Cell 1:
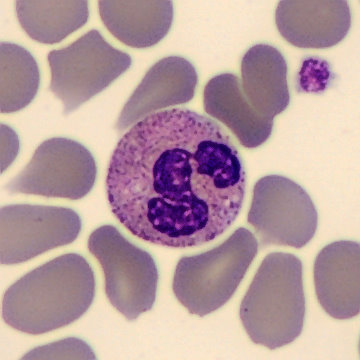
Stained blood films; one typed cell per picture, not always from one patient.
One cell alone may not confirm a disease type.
Neutrophil.
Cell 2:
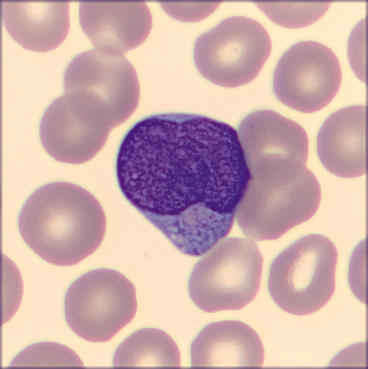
Myeloblast.
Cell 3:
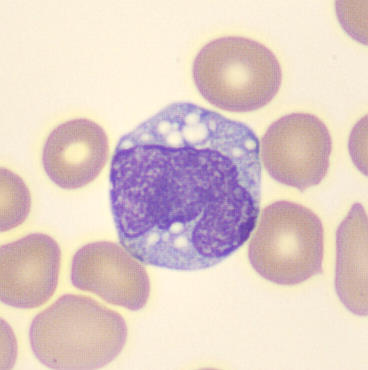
Monocyte.
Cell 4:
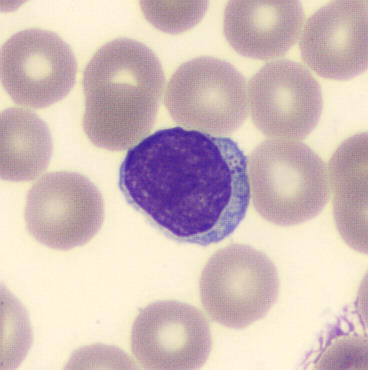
Lymphocyte.